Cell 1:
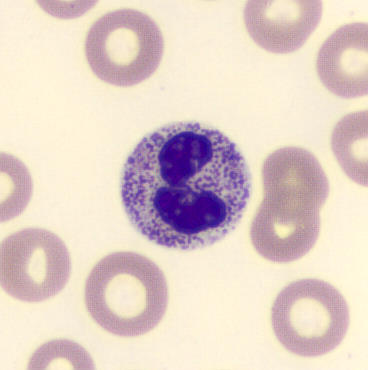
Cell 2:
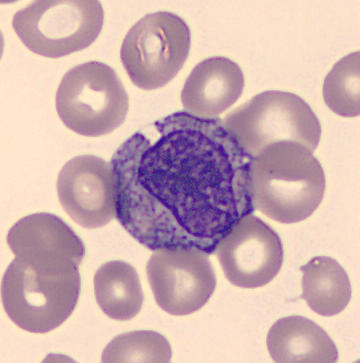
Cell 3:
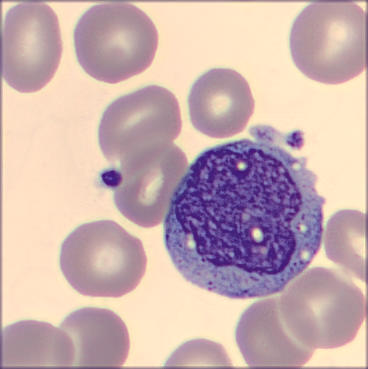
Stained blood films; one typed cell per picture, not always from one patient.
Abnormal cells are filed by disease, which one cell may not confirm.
Cell 1: neutrophil
Cell 2: myelocyte
Cell 3: monocyte